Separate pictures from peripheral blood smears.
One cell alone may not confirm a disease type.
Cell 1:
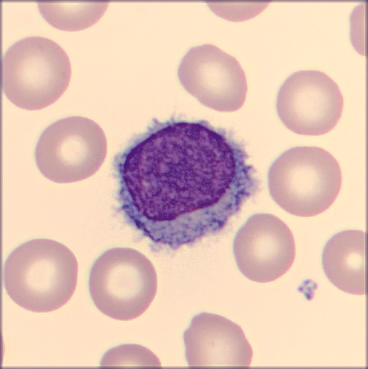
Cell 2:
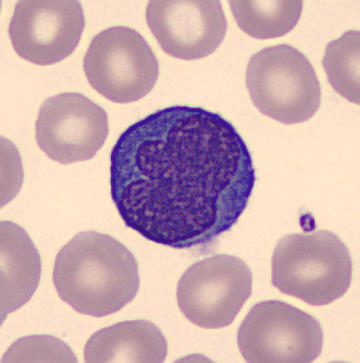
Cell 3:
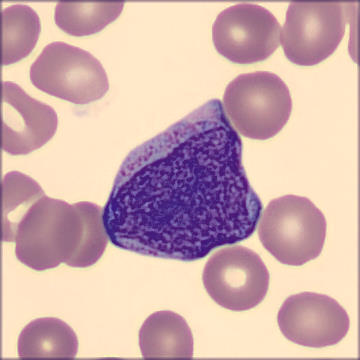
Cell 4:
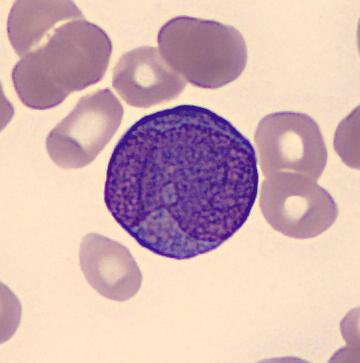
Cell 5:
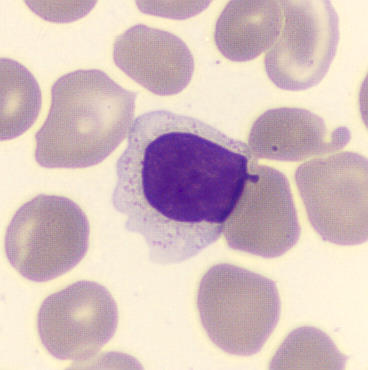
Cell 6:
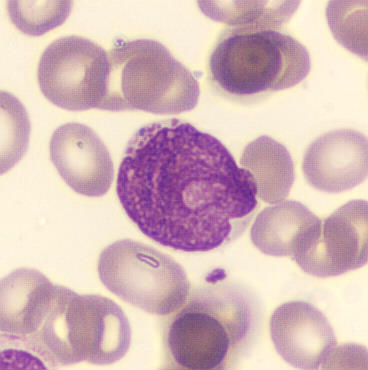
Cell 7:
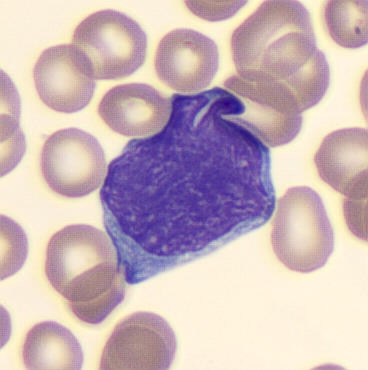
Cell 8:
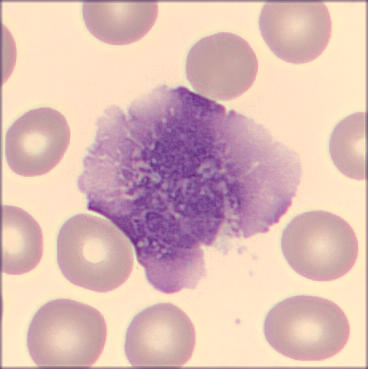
Cell 1: marginal zone lymphoma cell
Cell 2: hyperbasophilic/activated lymphocyte
Cell 3: acute promyelocytic leukemia (AML-M3) cell
Cell 4: acute promyelocytic leukemia (AML-M3) cell
Cell 5: lymphocyte
Cell 6: lymphoblast
Cell 7: mantle cell lymphoma cell
Cell 8: lysed cell